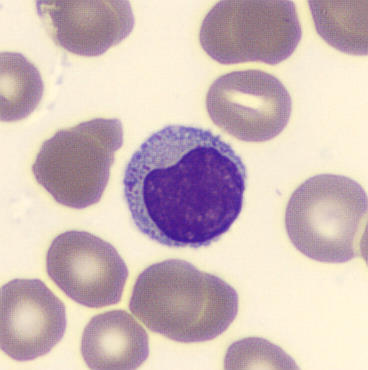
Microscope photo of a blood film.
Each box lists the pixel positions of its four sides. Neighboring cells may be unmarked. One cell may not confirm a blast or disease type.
Lymphocyte: left=120, top=122, right=250, bottom=251